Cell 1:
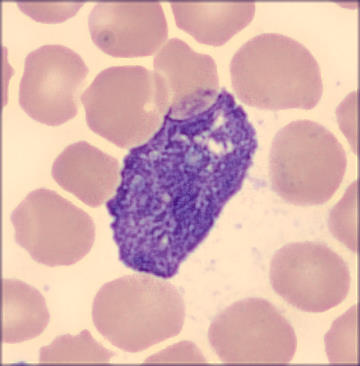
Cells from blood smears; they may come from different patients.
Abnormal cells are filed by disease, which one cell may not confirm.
Lysed cell.
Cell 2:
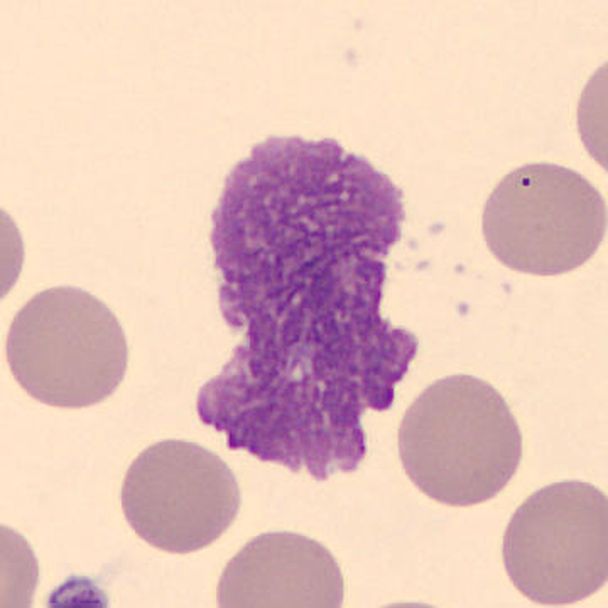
Lysed cell.
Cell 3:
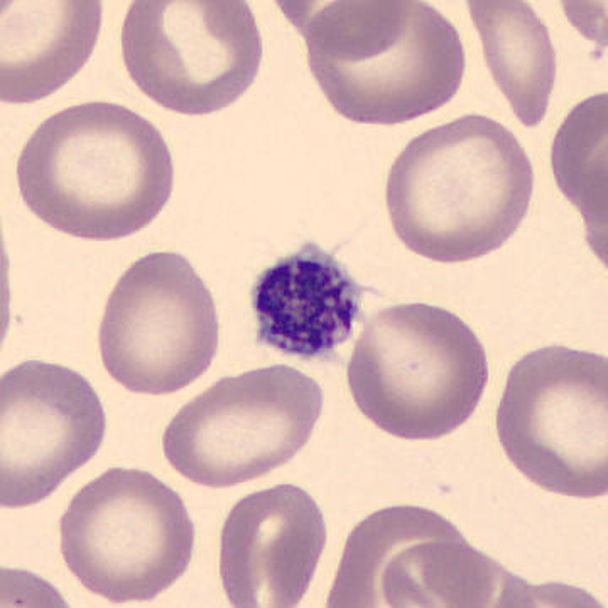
Giant platelet.